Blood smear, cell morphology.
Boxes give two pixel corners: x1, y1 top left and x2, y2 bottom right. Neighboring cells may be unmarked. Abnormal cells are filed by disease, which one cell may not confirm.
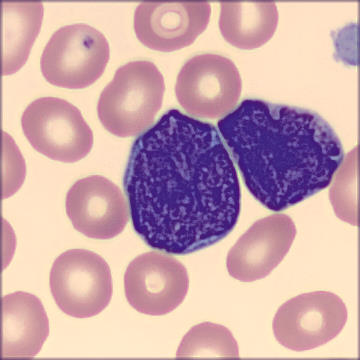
Undifferentiated blast: x1=121 y1=109 x2=242 y2=255
Undifferentiated blast: x1=218 y1=95 x2=343 y2=210